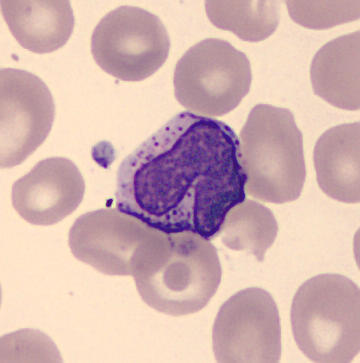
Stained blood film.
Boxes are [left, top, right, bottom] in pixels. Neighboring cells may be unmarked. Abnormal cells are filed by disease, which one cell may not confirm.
Metamyelocyte: [117, 109, 249, 238]